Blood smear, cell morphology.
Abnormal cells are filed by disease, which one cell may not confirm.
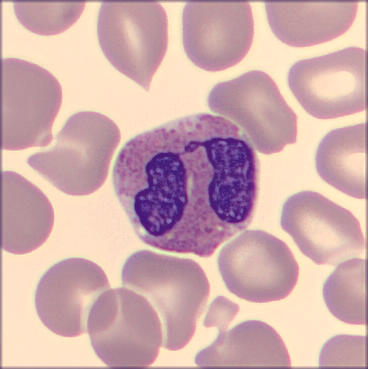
This is an eosinophil.